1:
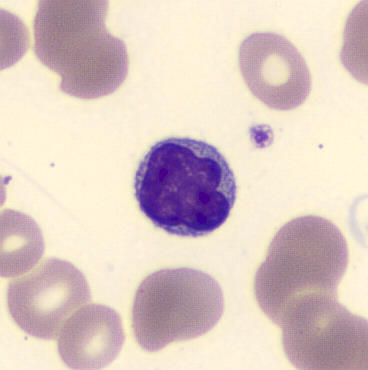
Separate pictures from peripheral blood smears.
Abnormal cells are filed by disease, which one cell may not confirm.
Lymphocyte.
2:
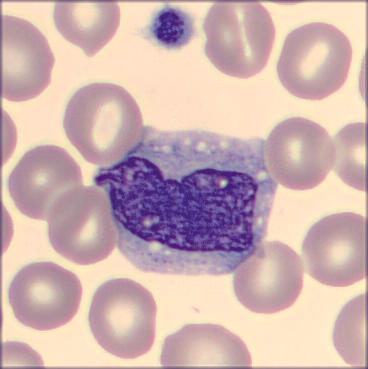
Monocyte.
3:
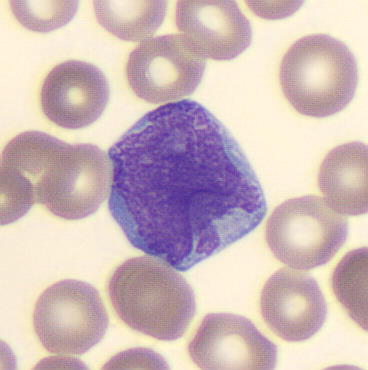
Undifferentiated blast.